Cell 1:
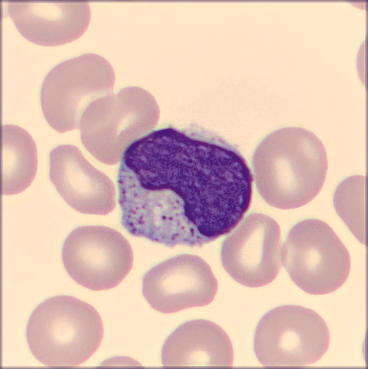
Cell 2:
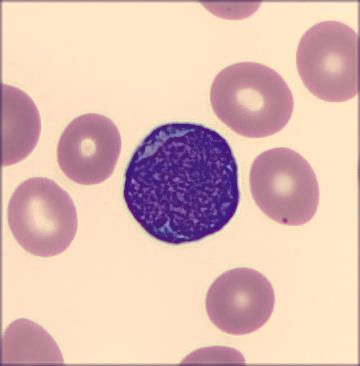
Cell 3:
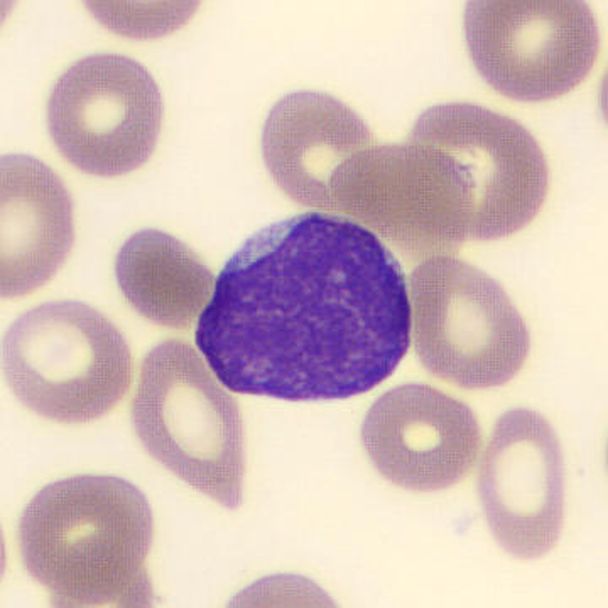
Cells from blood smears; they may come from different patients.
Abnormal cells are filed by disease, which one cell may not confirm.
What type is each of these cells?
Cell 1: large granular lymphocyte
Cell 2: lymphoblast
Cell 3: undifferentiated blast